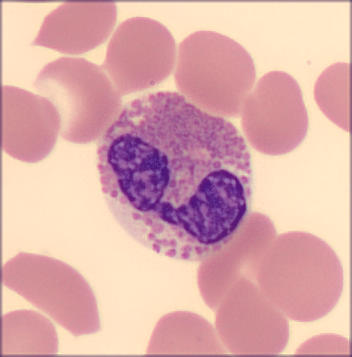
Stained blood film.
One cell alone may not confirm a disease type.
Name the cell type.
The cell is an eosinophil.